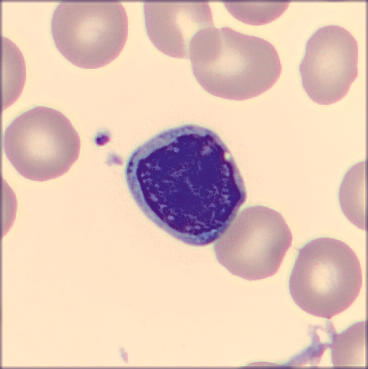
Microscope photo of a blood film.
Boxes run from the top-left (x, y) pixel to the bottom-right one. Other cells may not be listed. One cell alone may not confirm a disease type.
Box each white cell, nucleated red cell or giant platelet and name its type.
Chronic lymphocytic leukemia cell: (125, 122) to (246, 247)